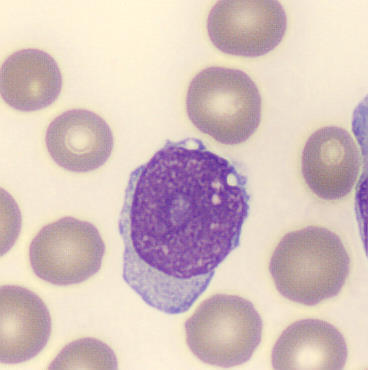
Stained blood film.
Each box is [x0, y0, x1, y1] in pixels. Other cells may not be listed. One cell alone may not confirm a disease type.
Undifferentiated blast: [113, 135, 254, 315]